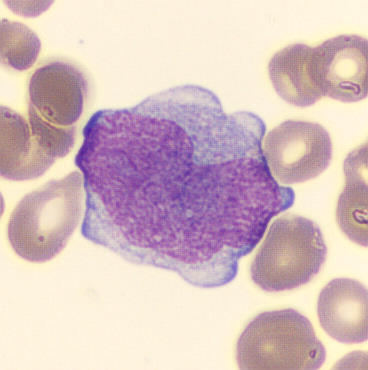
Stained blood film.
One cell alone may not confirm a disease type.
Classified as an acute promyelocytic leukemia (AML-M3) cell.